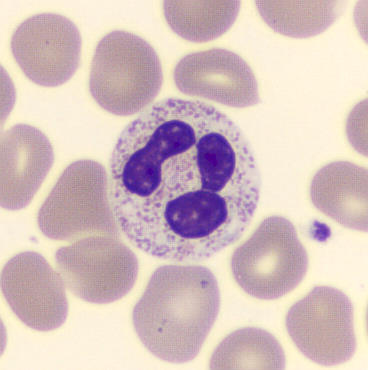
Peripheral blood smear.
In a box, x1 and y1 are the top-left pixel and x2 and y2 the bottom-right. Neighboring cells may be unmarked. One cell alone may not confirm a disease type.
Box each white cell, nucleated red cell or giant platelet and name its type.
Neutrophil: x1=108 y1=96 x2=262 y2=263